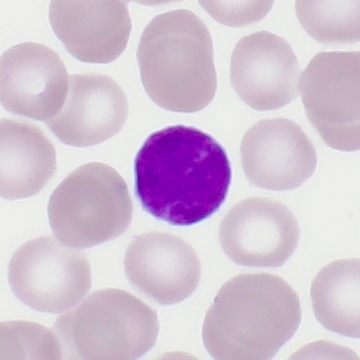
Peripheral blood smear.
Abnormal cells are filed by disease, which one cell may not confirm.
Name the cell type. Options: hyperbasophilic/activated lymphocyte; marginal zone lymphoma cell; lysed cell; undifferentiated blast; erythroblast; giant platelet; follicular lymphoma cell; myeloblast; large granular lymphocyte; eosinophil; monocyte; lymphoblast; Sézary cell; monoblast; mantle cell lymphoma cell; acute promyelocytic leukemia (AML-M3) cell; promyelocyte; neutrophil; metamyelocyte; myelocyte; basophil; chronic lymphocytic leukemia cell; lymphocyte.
This is a follicular lymphoma cell.